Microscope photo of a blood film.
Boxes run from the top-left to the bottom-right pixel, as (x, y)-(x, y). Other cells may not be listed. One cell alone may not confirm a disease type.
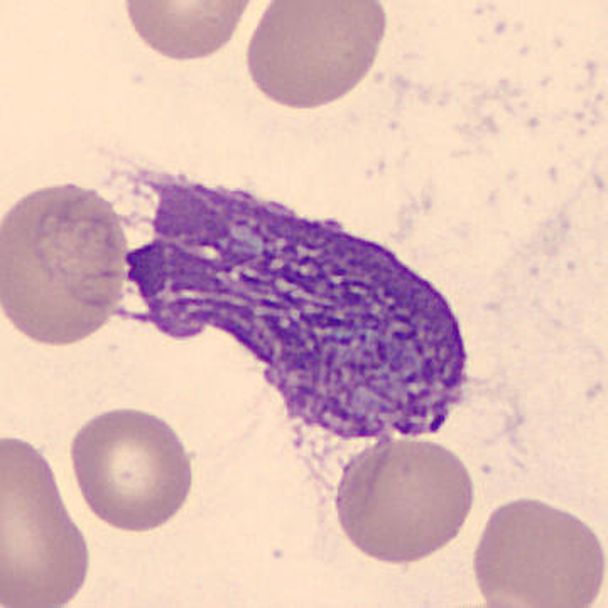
Lysed cell: (116, 166)-(471, 491)